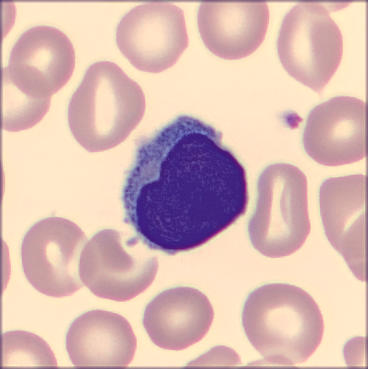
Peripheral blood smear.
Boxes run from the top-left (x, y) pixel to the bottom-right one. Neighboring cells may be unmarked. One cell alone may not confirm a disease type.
Sézary cell: (121, 110) to (248, 256)